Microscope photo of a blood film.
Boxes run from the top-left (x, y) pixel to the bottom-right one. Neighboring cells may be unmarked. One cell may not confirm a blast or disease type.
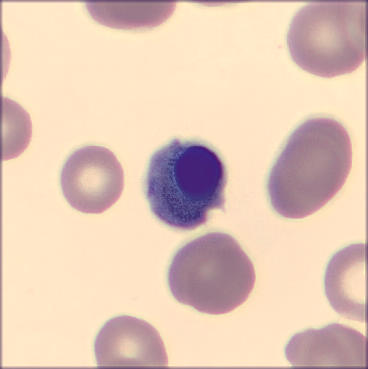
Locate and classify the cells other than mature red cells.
Erythroblast: (142, 136) to (227, 229)